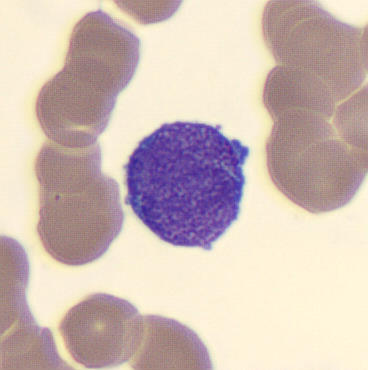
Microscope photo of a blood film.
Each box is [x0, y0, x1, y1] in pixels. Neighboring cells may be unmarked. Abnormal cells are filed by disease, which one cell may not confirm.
Undifferentiated blast: [121, 115, 253, 254]